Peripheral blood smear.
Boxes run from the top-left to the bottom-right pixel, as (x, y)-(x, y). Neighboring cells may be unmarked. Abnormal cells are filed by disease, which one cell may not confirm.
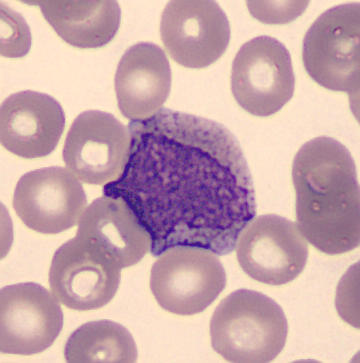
Myelocyte: (104, 108)-(257, 258)